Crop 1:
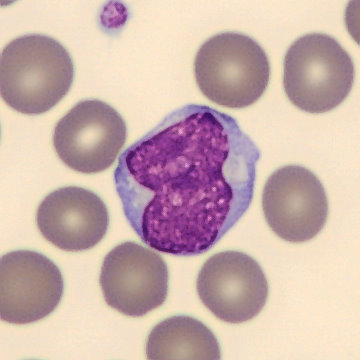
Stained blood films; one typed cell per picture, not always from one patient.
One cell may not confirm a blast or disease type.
Follicular lymphoma cell.
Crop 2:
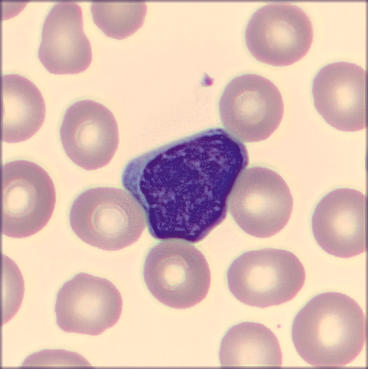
Chronic lymphocytic leukemia cell.
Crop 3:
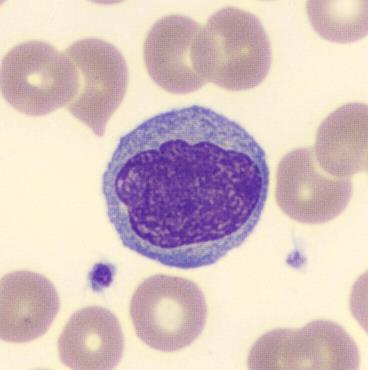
Monocyte.